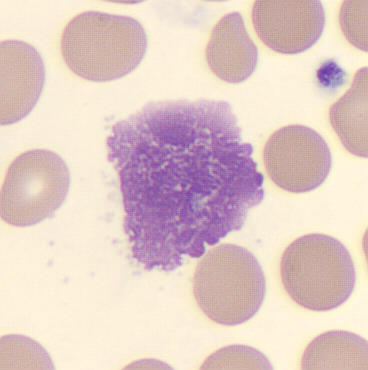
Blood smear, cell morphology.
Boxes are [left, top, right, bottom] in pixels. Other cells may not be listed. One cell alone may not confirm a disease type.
[105, 98, 264, 274]: lysed cell